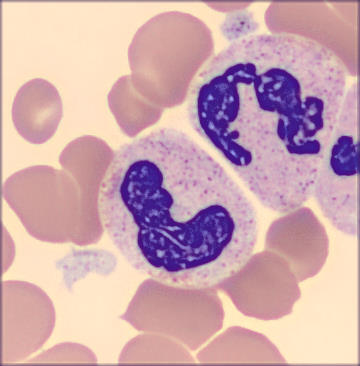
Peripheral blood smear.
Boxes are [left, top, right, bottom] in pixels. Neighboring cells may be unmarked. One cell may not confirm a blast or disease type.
Neutrophil: [96, 127, 256, 291]
Neutrophil: [190, 33, 346, 213]